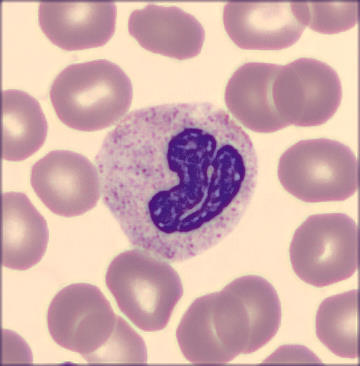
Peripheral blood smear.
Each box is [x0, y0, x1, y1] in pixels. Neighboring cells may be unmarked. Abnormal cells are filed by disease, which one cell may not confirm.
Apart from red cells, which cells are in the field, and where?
Neutrophil: [96, 98, 258, 263]